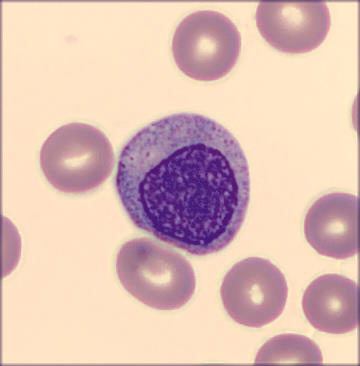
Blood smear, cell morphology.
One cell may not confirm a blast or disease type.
Classified as a myelocyte.